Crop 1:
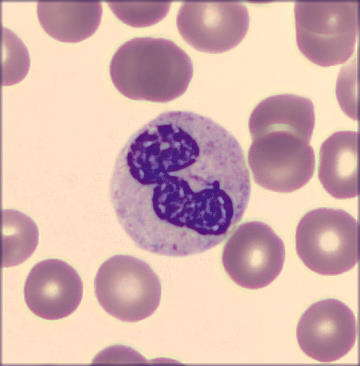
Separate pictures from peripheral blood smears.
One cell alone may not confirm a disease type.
Neutrophil.
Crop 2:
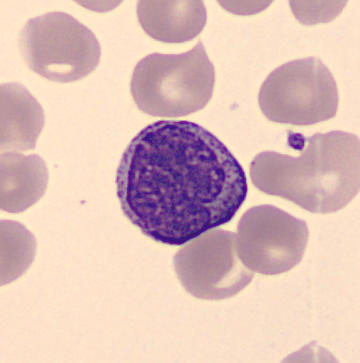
Metamyelocyte.